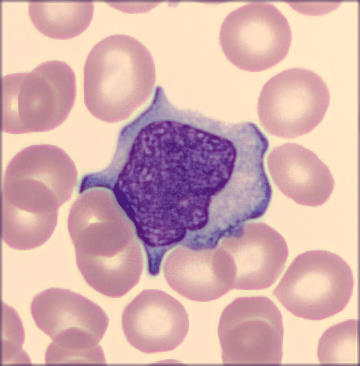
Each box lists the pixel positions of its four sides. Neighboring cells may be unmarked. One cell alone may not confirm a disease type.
Stained blood film.
Hyperbasophilic/activated lymphocyte: left=106, top=96, right=270, bottom=269